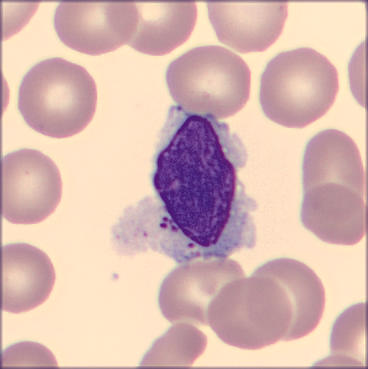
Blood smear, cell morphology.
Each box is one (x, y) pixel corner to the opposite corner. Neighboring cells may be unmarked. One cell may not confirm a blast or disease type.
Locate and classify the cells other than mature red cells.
Large granular lymphocyte: (150, 104) to (252, 264)